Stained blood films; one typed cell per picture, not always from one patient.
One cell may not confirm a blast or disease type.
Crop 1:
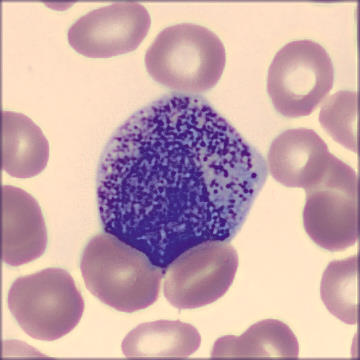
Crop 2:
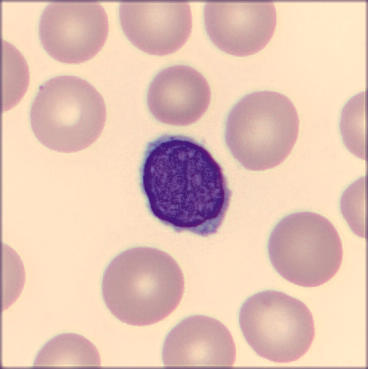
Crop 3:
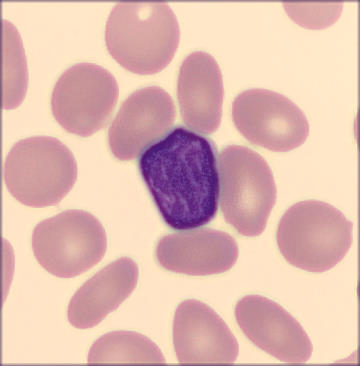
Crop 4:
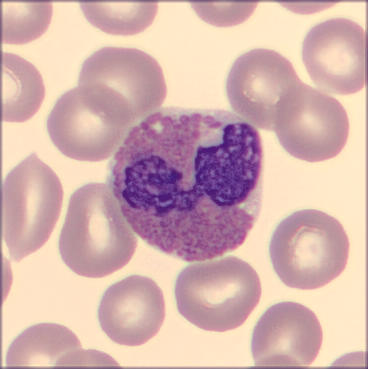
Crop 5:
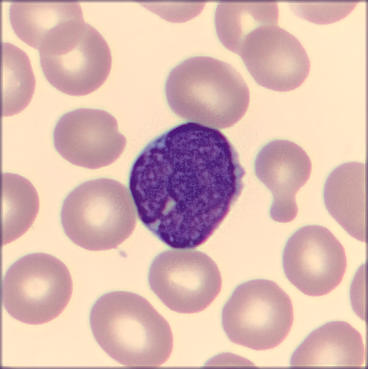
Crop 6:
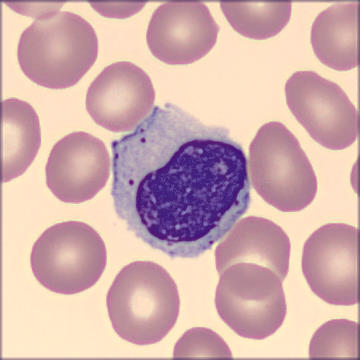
Crop 1: promyelocyte
Crop 2: follicular lymphoma cell
Crop 3: lymphoblast
Crop 4: eosinophil
Crop 5: lymphoblast
Crop 6: large granular lymphocyte